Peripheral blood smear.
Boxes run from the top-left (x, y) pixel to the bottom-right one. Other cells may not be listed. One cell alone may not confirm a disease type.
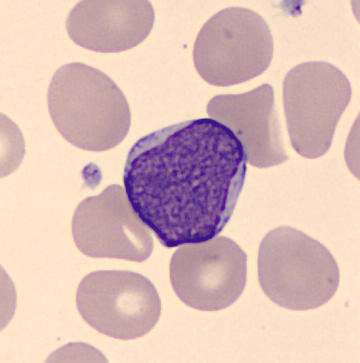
Mantle cell lymphoma cell: (122, 115) to (249, 248)